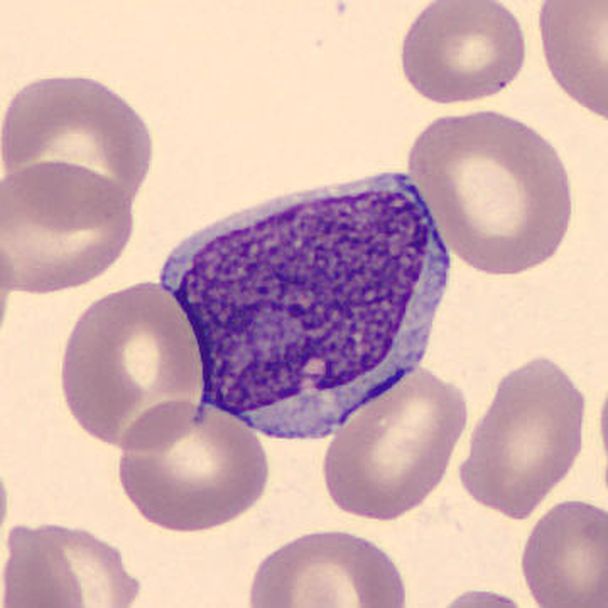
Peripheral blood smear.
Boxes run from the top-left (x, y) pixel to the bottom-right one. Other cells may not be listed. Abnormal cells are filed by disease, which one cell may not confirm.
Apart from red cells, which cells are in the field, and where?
Myeloblast: (158, 171) to (455, 442)